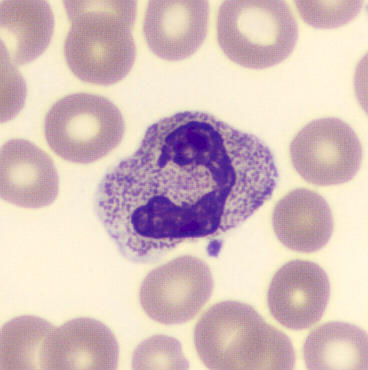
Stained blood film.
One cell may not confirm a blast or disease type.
Neutrophil.